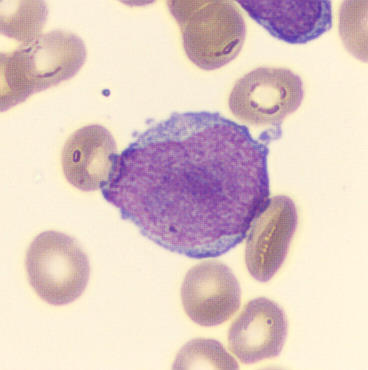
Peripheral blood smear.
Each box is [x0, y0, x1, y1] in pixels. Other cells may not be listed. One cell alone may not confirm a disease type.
[101, 106, 275, 259]: acute promyelocytic leukemia (AML-M3) cell